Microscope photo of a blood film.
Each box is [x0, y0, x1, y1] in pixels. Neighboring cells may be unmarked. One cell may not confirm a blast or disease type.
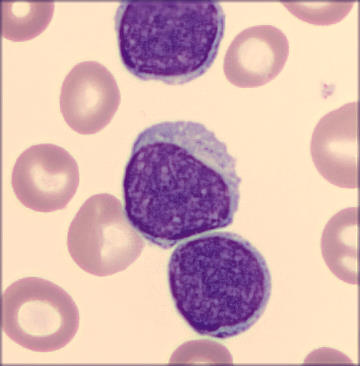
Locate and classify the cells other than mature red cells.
Chronic lymphocytic leukemia cell: [114, 0, 225, 86]
Chronic lymphocytic leukemia cell: [120, 119, 241, 249]
Chronic lymphocytic leukemia cell: [165, 232, 273, 338]
3 cells are marked: chronic lymphocytic leukemia cell (3).